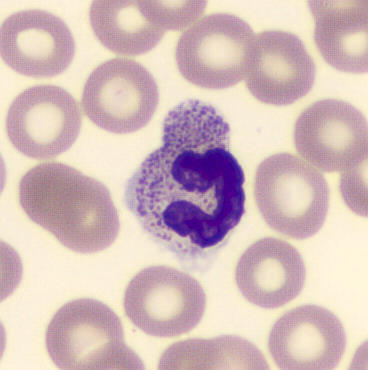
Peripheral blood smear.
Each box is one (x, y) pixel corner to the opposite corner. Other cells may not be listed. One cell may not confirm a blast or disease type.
Neutrophil: (123, 99) to (250, 271)